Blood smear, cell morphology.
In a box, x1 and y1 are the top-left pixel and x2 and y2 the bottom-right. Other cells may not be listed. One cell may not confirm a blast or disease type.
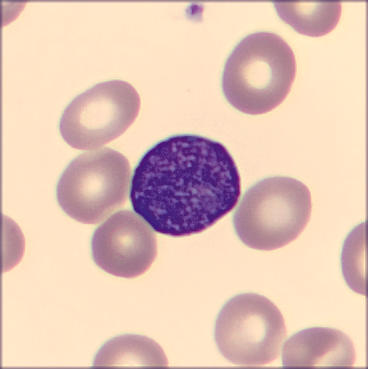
Lymphoblast: x1=128 y1=132 x2=241 y2=239